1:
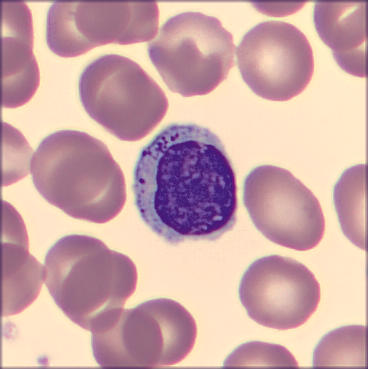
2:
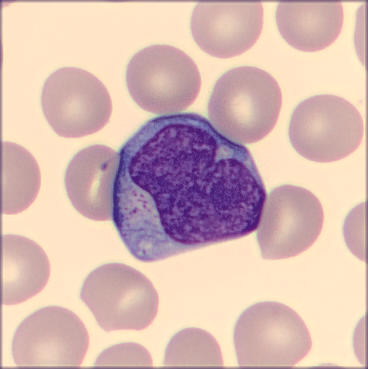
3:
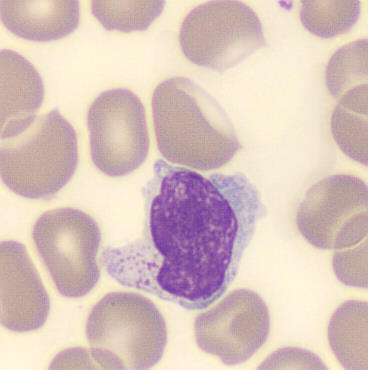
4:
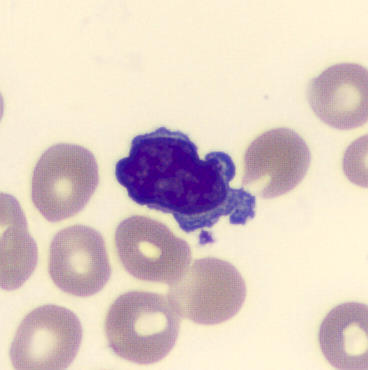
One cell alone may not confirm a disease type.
Separate pictures from peripheral blood smears.
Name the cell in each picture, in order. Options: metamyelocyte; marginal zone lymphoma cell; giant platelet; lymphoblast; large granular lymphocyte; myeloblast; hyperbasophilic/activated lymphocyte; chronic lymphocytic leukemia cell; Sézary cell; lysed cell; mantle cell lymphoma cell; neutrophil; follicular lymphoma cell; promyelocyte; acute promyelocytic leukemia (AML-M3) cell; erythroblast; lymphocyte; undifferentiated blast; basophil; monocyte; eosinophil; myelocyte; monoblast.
1: large granular lymphocyte
2: large granular lymphocyte
3: large granular lymphocyte
4: lymphocyte